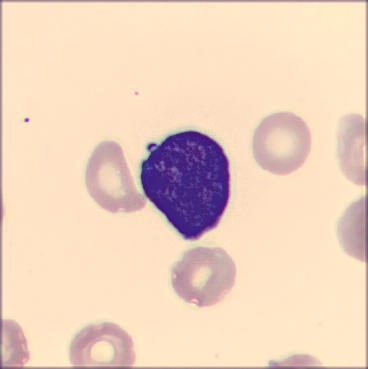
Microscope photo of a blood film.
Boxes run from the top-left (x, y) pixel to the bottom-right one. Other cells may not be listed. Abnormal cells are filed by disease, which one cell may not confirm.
(138, 125) to (233, 240): lymphoblast